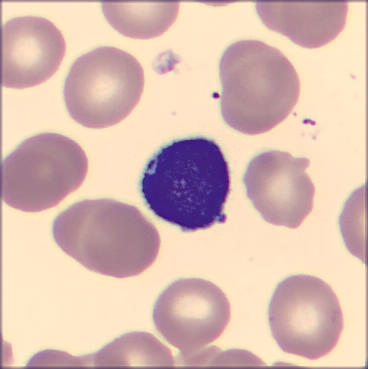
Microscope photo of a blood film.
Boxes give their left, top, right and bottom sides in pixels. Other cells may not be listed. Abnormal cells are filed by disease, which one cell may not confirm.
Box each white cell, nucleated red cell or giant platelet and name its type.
Lymphocyte: left=137, top=134, right=232, bottom=231